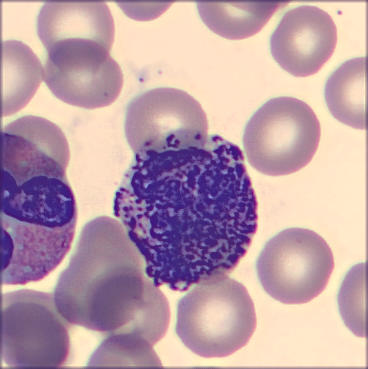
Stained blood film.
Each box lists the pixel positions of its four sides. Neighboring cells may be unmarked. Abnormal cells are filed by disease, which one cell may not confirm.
Basophil: left=111, top=129, right=260, bottom=291